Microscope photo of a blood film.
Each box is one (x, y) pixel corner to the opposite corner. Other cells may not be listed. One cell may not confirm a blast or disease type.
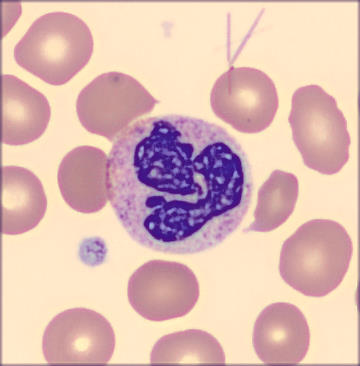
(104, 113) to (253, 258): neutrophil